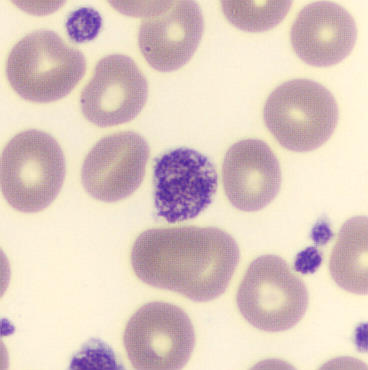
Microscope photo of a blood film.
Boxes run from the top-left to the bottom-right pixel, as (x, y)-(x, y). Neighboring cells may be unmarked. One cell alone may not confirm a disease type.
Giant platelet: (41, 6)-(119, 38)
Giant platelet: (149, 143)-(220, 222)